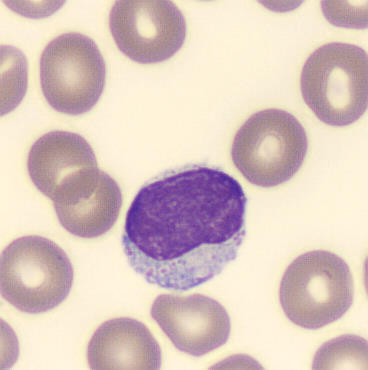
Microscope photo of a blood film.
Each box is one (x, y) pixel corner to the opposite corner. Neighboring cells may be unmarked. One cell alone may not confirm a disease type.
Large granular lymphocyte: (120, 161) to (250, 294)